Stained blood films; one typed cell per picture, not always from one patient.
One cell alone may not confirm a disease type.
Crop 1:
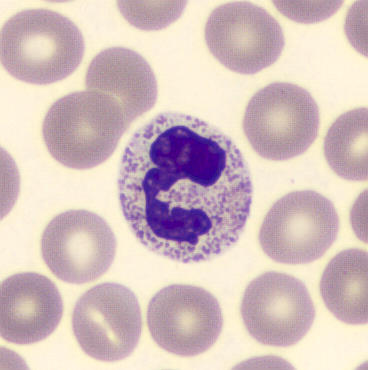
Neutrophil.
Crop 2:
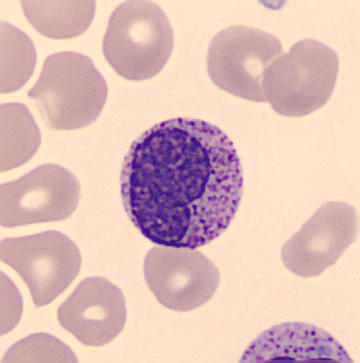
Metamyelocyte.
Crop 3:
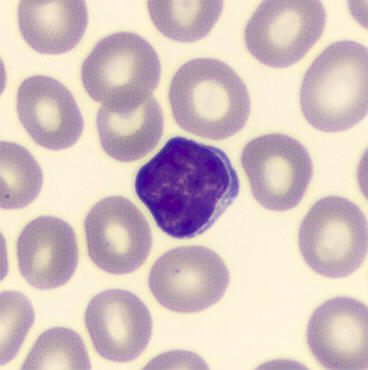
Chronic lymphocytic leukemia cell.
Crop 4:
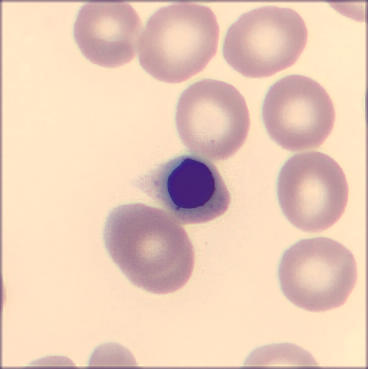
Erythroblast.
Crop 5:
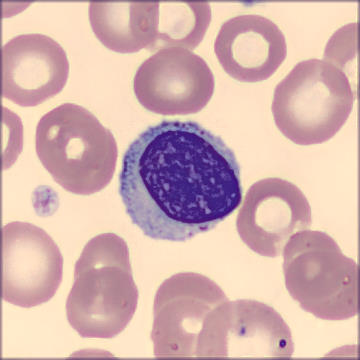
Large granular lymphocyte.
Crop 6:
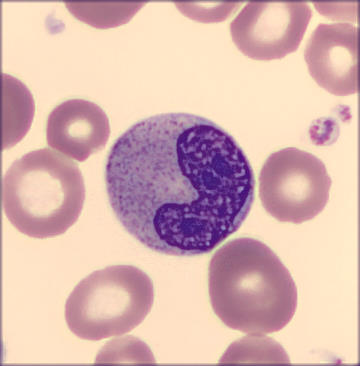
Metamyelocyte.
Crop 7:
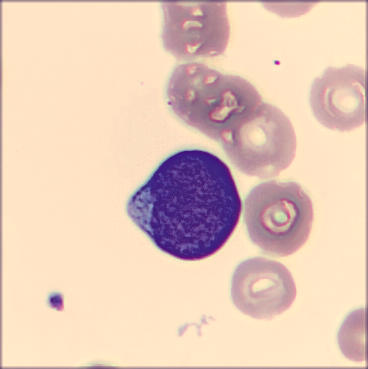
Lymphoblast.
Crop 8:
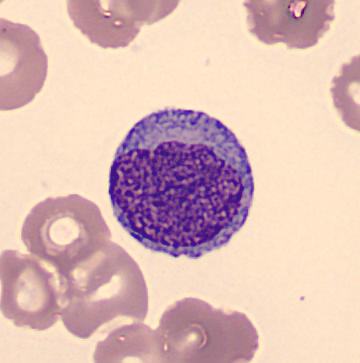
Monoblast.